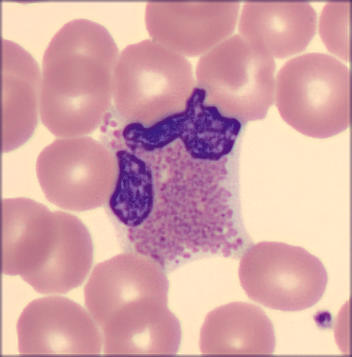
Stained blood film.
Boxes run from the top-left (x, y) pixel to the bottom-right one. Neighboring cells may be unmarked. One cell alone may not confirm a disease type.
Eosinophil: (104, 91) to (249, 273)